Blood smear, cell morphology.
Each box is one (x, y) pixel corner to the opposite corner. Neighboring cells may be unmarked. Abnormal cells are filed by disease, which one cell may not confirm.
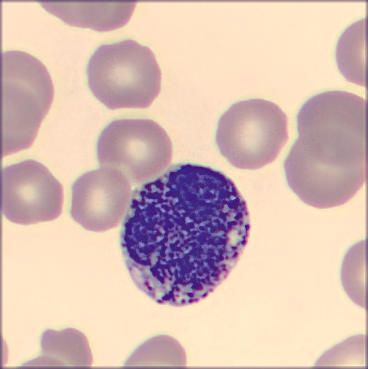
(117, 160) to (252, 308): basophil